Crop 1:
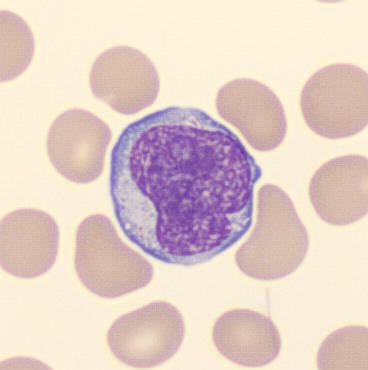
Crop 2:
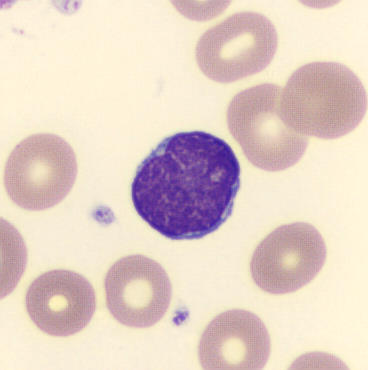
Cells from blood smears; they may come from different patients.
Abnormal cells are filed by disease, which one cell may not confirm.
Crop 1: hyperbasophilic/activated lymphocyte
Crop 2: mantle cell lymphoma cell